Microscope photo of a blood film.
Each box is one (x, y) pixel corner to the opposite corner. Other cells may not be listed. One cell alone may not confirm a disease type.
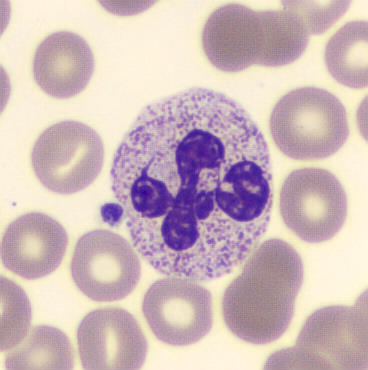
(109, 85) to (273, 284): neutrophil